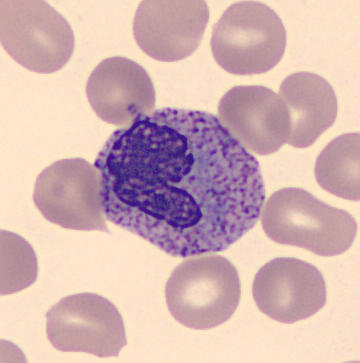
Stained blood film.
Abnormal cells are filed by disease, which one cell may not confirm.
Classified as a metamyelocyte.